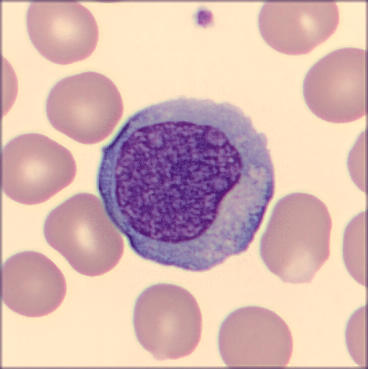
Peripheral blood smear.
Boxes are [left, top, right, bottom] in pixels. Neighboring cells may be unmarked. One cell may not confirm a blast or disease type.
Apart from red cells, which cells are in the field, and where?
Hyperbasophilic/activated lymphocyte: [93, 96, 277, 274]